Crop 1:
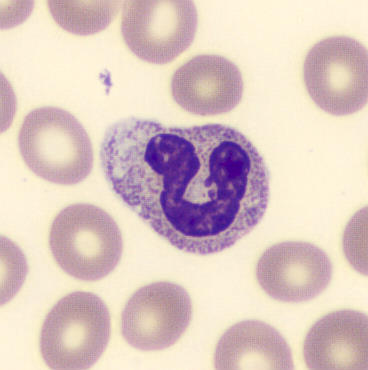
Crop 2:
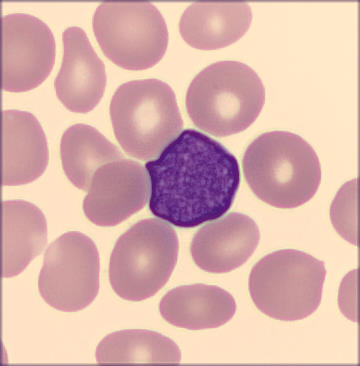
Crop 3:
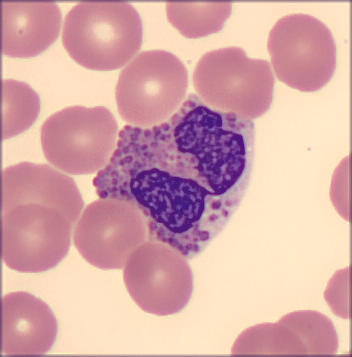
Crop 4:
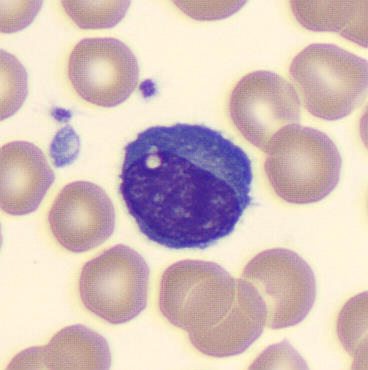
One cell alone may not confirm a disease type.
Stained blood films; one typed cell per picture, not always from one patient.
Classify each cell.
Crop 1: neutrophil
Crop 2: lymphoblast
Crop 3: eosinophil
Crop 4: hyperbasophilic/activated lymphocyte